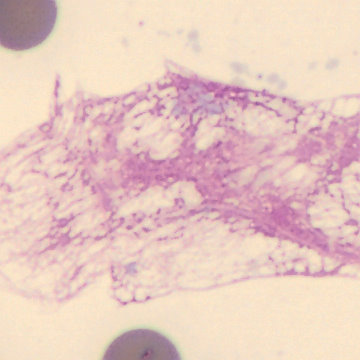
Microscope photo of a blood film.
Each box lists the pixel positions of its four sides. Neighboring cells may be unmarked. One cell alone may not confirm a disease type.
left=9, top=56, right=350, bottom=298: lysed cell